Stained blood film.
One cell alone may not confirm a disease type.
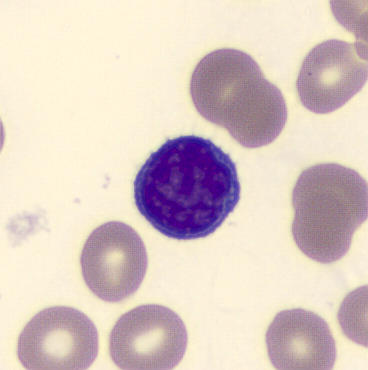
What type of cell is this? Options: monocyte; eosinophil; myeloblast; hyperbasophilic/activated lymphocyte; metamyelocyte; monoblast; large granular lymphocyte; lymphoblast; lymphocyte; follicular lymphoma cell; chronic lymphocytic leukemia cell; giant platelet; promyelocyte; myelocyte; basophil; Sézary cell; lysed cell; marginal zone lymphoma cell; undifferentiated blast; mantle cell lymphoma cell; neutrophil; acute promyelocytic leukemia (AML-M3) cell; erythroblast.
Lymphocyte.